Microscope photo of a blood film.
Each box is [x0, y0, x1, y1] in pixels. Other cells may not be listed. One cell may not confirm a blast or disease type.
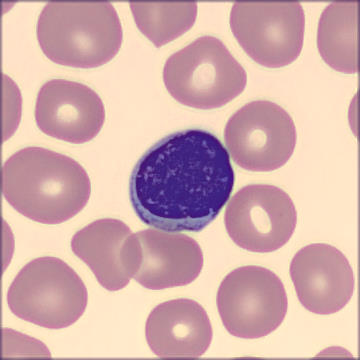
[128, 125, 236, 233]: chronic lymphocytic leukemia cell